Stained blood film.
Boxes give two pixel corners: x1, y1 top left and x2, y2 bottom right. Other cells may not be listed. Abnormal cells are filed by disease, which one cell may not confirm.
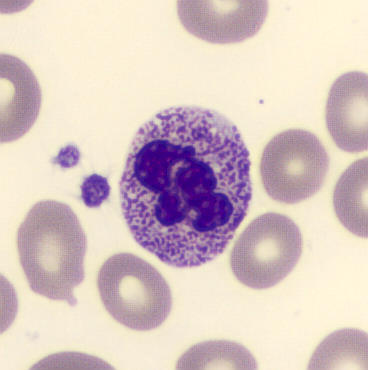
x1=116 y1=105 x2=257 y2=270: neutrophil